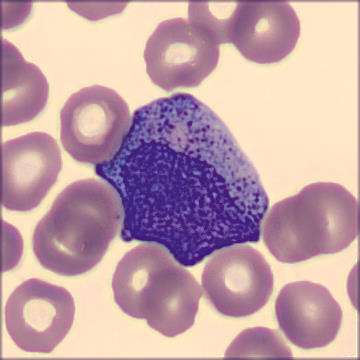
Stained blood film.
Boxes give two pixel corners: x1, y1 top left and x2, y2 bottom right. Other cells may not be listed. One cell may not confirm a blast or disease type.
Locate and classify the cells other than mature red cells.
Acute promyelocytic leukemia (AML-M3) cell: x1=94 y1=93 x2=270 y2=268